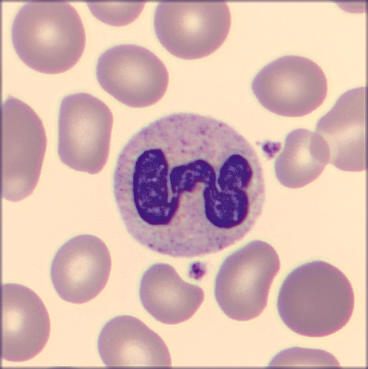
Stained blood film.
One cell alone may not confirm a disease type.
This is a neutrophil.